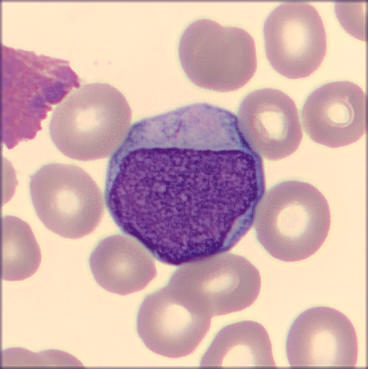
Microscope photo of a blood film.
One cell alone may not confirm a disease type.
Cell type: myeloblast.